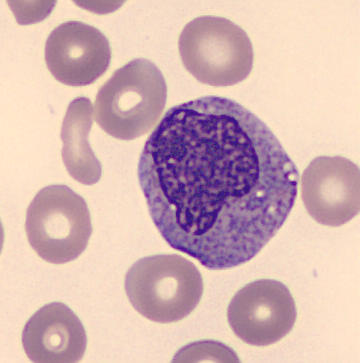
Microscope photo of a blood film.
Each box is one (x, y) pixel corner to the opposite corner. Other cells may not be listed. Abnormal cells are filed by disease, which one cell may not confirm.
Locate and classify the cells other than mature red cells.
Myelocyte: (135, 95) to (299, 271)